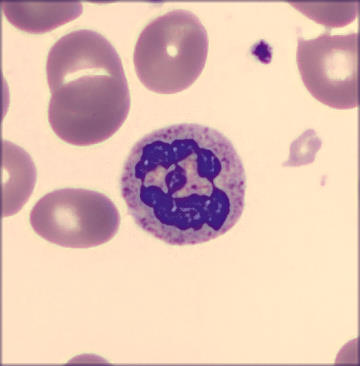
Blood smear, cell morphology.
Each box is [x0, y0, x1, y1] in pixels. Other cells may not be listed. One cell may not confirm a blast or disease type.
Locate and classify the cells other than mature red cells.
Neutrophil: [119, 120, 247, 248]